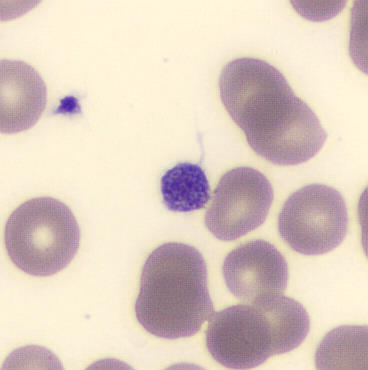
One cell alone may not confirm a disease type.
Stained blood film.
Giant platelet.